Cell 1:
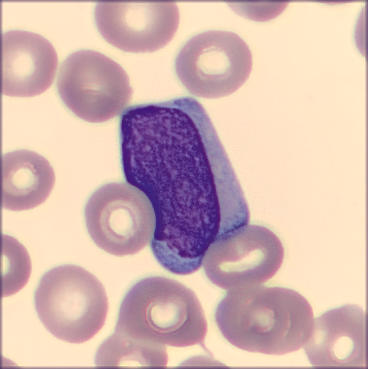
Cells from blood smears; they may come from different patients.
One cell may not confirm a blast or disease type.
Undifferentiated blast.
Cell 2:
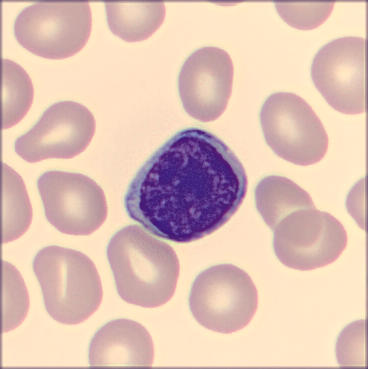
Chronic lymphocytic leukemia cell.
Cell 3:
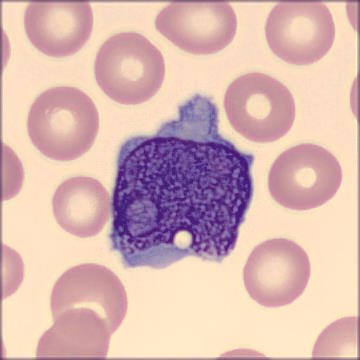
Undifferentiated blast.
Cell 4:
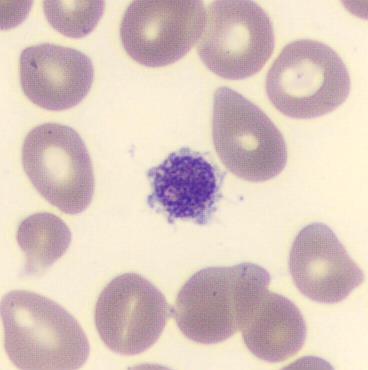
Giant platelet.
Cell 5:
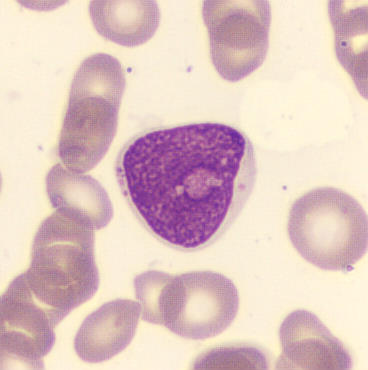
Lymphoblast.
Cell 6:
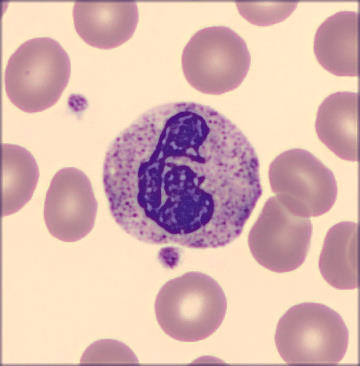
Neutrophil.